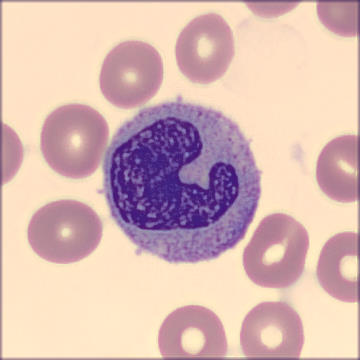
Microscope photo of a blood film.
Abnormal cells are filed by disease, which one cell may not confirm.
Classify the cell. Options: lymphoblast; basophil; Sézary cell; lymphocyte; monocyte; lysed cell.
This is a monocyte.